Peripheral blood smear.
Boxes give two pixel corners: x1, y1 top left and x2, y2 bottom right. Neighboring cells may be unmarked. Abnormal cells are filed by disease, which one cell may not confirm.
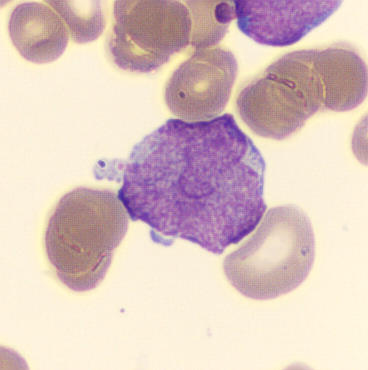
Acute promyelocytic leukemia (AML-M3) cell: x1=117 y1=107 x2=270 y2=256